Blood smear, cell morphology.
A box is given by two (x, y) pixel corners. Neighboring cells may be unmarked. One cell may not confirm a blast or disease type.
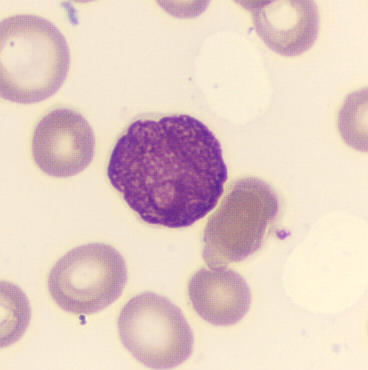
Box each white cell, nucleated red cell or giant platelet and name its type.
Lymphoblast: (106, 109)-(228, 231)